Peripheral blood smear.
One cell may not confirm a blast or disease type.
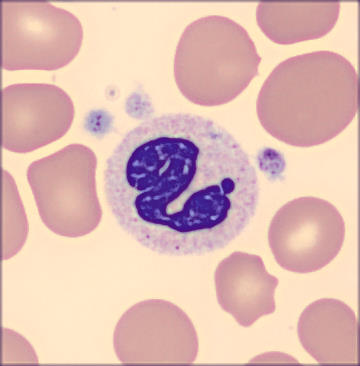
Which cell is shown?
The cell is a neutrophil.